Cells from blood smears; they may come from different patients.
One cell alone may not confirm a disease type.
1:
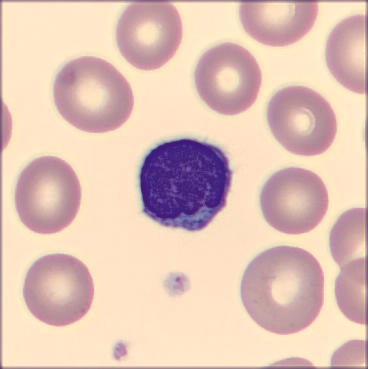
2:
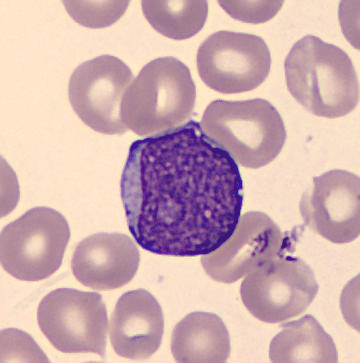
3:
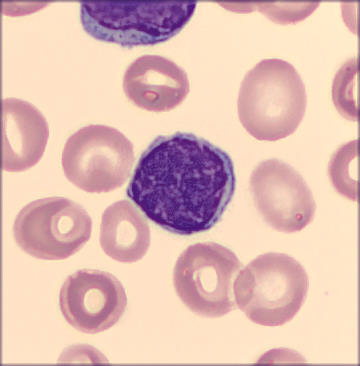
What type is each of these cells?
1: lymphocyte
2: lymphoblast
3: chronic lymphocytic leukemia cell